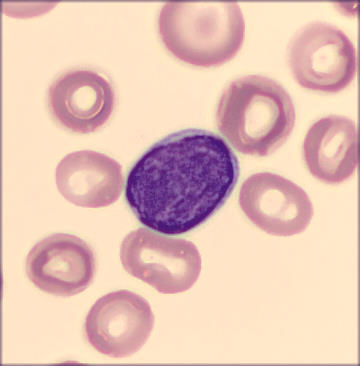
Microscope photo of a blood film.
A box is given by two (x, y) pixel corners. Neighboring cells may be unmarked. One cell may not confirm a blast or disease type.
Chronic lymphocytic leukemia cell: (123, 125)-(239, 236)